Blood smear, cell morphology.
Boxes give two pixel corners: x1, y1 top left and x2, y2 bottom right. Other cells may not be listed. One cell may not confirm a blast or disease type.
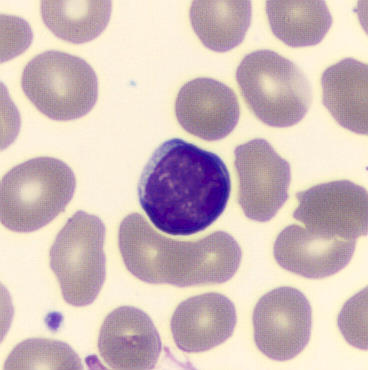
x1=135 y1=136 x2=233 y2=236: chronic lymphocytic leukemia cell